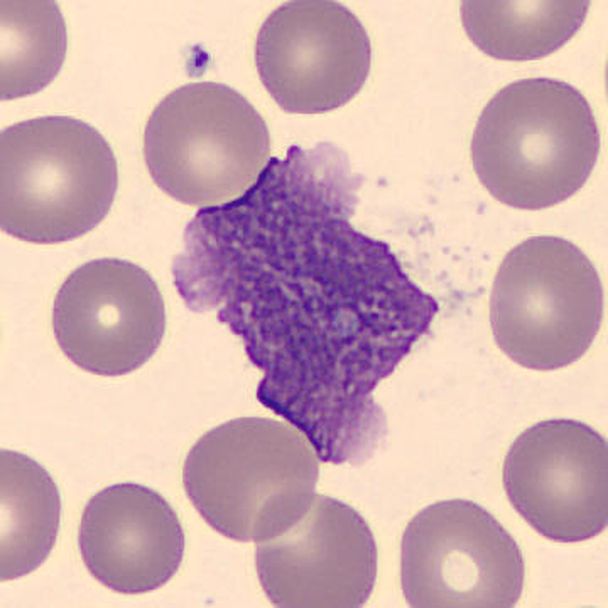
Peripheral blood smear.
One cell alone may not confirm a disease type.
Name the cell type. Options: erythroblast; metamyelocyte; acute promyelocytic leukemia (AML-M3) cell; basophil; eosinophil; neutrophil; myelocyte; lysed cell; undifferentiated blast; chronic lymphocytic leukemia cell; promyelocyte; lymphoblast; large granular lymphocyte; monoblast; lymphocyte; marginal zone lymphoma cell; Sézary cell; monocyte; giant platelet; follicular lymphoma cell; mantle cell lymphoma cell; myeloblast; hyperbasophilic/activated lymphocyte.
The cell is a lysed cell.